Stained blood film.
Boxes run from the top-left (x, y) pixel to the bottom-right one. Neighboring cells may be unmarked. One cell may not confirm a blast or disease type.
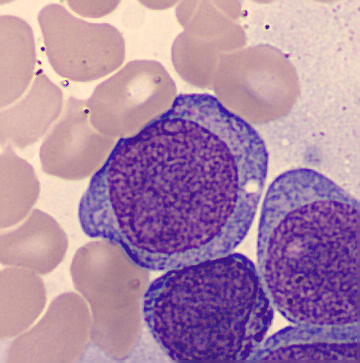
Monoblast: (81, 92) to (266, 274)